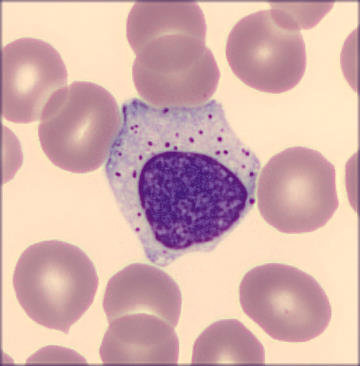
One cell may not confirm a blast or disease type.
Stained blood film.
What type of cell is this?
This is a large granular lymphocyte.